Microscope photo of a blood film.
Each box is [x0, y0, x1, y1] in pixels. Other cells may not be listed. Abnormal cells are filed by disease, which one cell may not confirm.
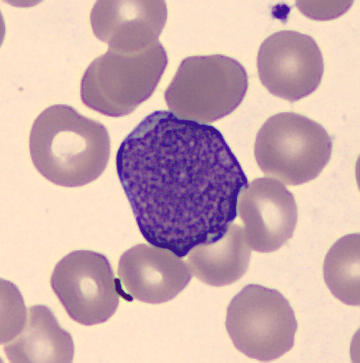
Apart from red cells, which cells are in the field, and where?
Lymphoblast: [113, 110, 248, 255]